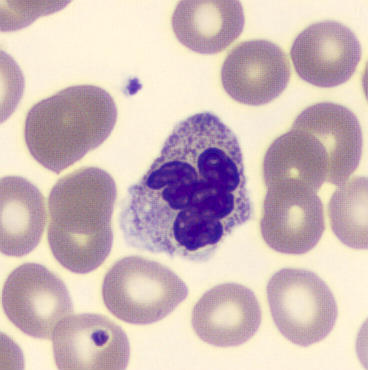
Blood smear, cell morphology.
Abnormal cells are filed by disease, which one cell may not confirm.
Classified as a neutrophil.